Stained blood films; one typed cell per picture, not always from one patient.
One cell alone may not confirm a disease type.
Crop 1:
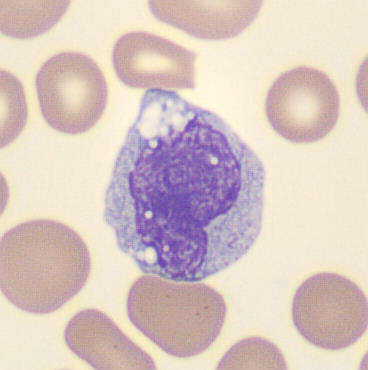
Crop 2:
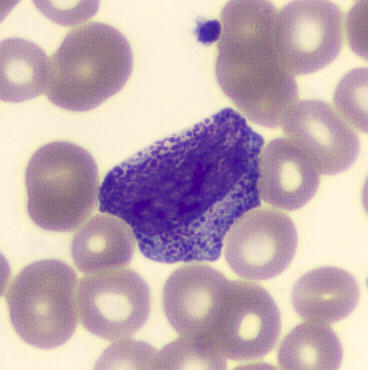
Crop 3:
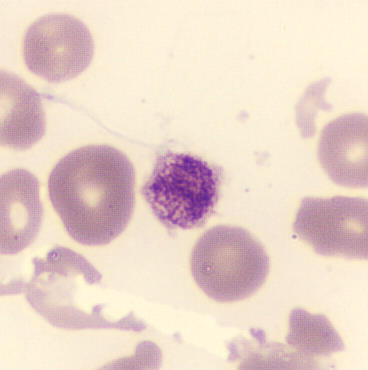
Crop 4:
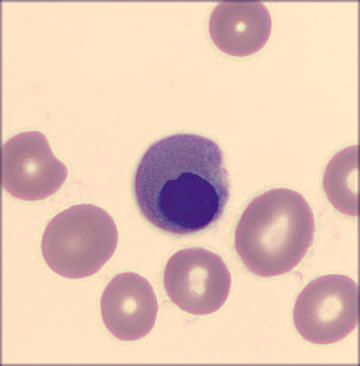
Crop 1: monocyte
Crop 2: promyelocyte
Crop 3: giant platelet
Crop 4: erythroblast